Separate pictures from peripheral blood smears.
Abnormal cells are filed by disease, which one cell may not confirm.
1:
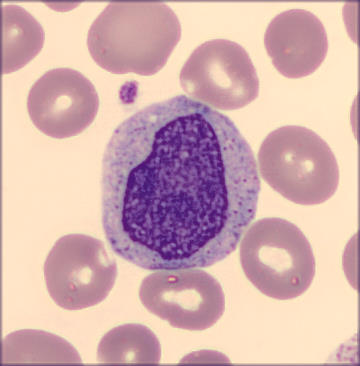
Monocyte.
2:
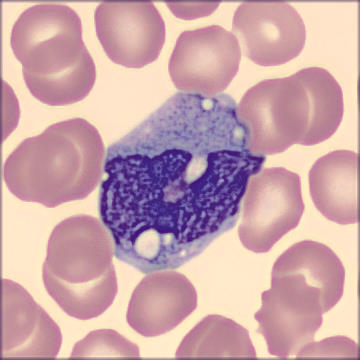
Monocyte.
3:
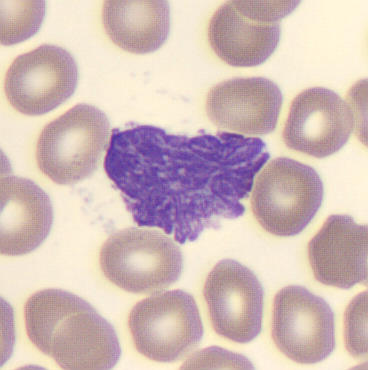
Lysed cell.